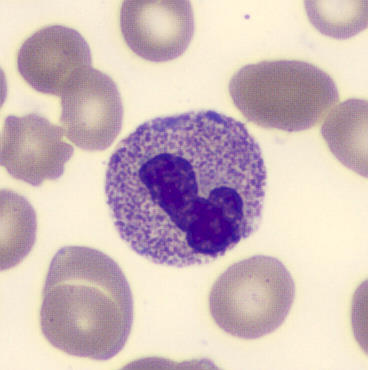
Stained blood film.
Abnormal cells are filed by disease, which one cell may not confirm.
The cell is a neutrophil.